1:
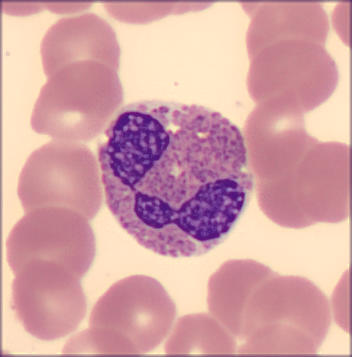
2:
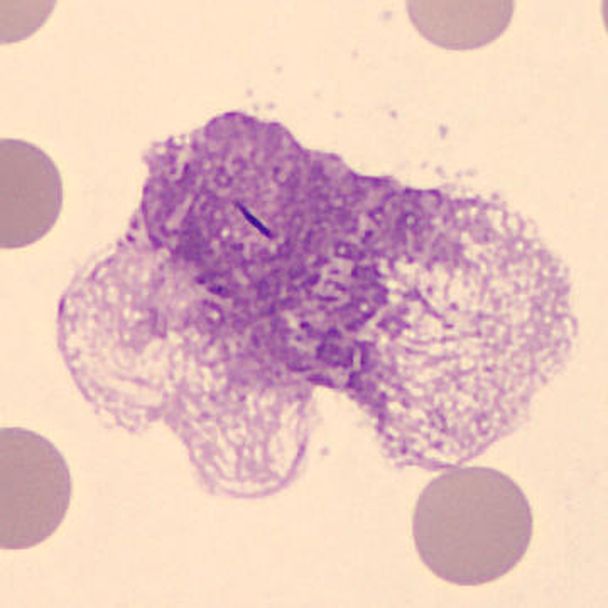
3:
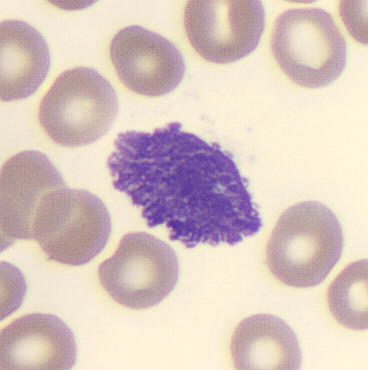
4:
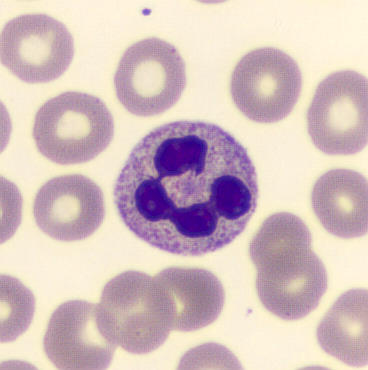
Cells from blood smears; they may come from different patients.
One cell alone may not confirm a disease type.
1: eosinophil
2: lysed cell
3: lysed cell
4: neutrophil